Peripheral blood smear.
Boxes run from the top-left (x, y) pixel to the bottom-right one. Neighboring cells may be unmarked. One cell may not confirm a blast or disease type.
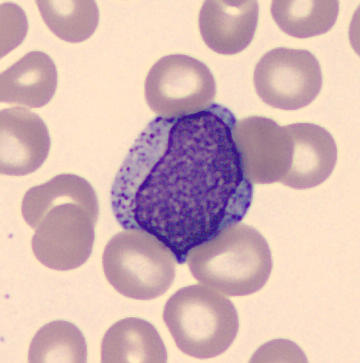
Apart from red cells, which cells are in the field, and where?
Myelocyte: (109, 102) to (254, 263)